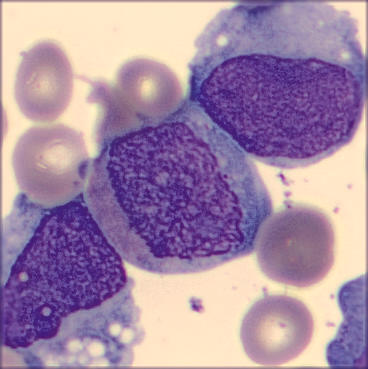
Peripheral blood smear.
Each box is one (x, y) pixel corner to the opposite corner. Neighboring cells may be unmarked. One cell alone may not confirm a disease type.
4 cells are marked: monoblast (3) and lysed cell (1).
Monoblast: (6, 196) to (146, 367)
Monoblast: (85, 100) to (272, 275)
Monoblast: (183, 2) to (364, 169)
Lysed cell: (322, 270) to (365, 369)